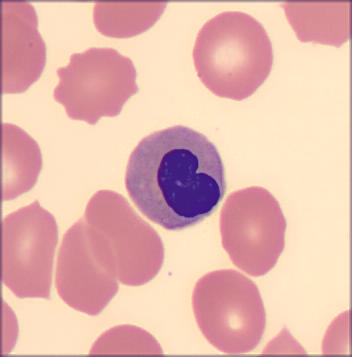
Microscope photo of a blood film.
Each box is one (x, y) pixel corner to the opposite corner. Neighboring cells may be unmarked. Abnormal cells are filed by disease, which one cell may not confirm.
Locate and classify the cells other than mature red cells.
Erythroblast: (125, 124) to (226, 231)